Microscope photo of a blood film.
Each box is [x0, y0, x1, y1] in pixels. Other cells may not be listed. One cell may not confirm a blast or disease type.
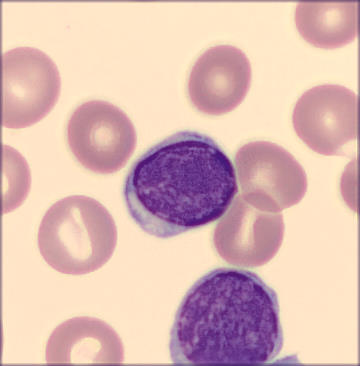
[123, 129, 236, 239]: chronic lymphocytic leukemia cell
[167, 266, 282, 365]: chronic lymphocytic leukemia cell